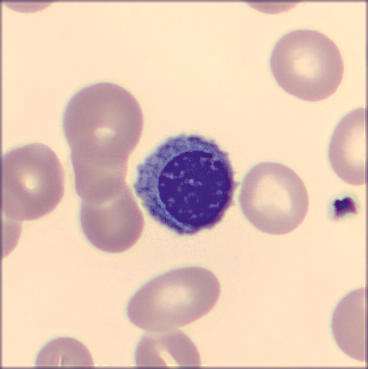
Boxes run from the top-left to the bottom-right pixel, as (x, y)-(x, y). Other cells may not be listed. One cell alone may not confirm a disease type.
Peripheral blood smear.
(133, 131)-(235, 236): erythroblast